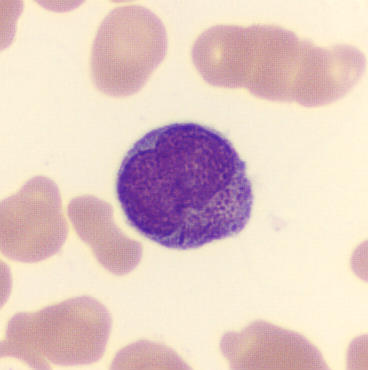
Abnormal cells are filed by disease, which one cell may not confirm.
Stained blood film.
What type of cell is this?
Acute promyelocytic leukemia (AML-M3) cell.